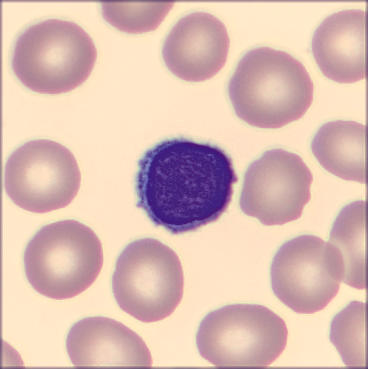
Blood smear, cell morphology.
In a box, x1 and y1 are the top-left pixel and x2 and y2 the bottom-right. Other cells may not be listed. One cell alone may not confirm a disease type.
Lymphocyte: x1=132 y1=134 x2=236 y2=234